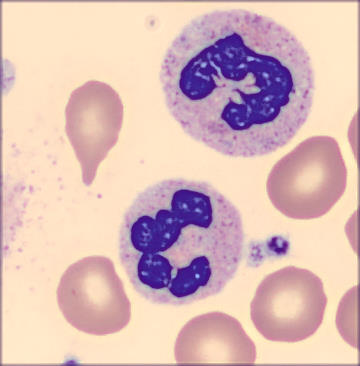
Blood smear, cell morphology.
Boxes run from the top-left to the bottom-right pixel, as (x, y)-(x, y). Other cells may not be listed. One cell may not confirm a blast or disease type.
(116, 176)-(244, 308): neutrophil
(157, 7)-(315, 159): neutrophil